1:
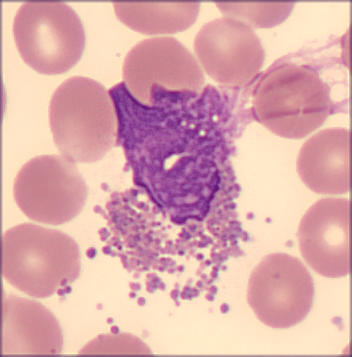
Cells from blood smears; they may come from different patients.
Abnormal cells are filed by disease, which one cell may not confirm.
Eosinophil.
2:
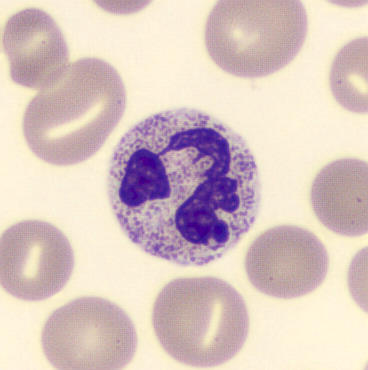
Neutrophil.